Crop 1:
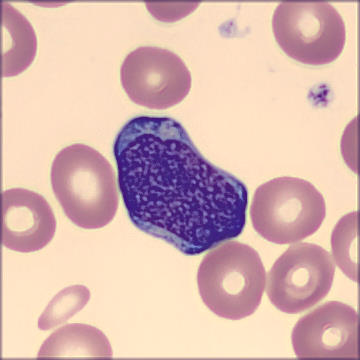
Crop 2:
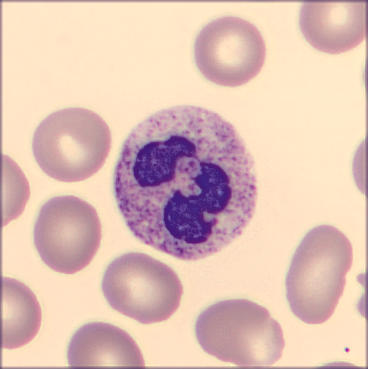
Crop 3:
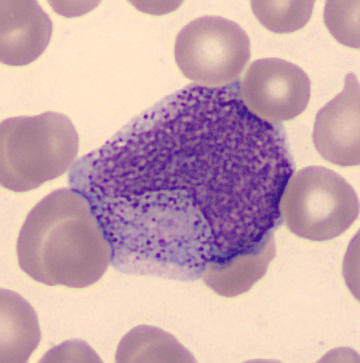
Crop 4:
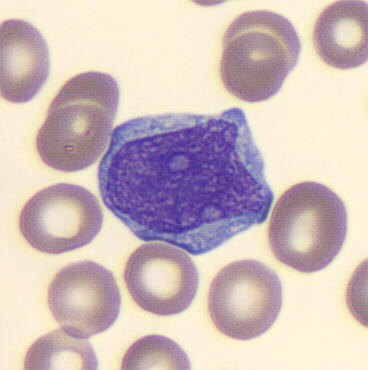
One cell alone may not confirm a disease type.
Stained blood films; one typed cell per picture, not always from one patient.
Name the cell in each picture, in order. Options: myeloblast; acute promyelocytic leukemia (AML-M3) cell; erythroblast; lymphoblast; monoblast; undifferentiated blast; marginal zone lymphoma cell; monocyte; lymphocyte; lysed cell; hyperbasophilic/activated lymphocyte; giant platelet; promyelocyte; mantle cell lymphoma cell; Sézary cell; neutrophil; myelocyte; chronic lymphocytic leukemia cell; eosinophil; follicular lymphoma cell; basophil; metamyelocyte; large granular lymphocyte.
Crop 1: undifferentiated blast
Crop 2: neutrophil
Crop 3: promyelocyte
Crop 4: undifferentiated blast